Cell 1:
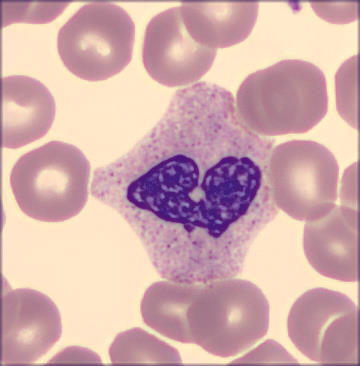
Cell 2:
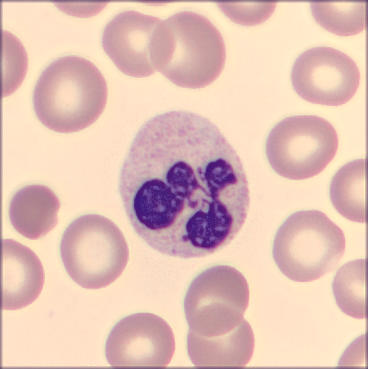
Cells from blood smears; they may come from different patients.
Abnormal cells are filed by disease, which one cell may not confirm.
Cell 1: neutrophil
Cell 2: neutrophil